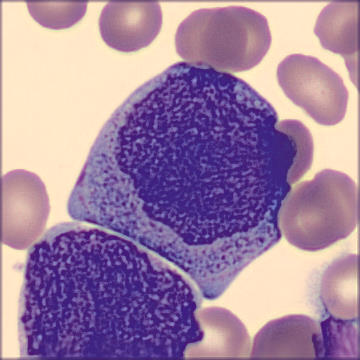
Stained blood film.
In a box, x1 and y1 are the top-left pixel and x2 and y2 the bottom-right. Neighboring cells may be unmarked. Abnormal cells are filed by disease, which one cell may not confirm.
x1=73 y1=59 x2=294 y2=299: acute promyelocytic leukemia (AML-M3) cell